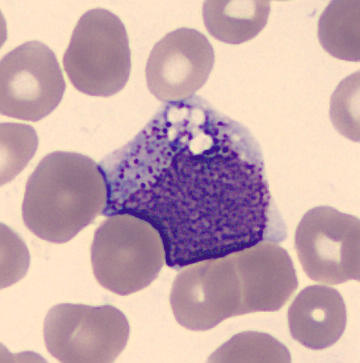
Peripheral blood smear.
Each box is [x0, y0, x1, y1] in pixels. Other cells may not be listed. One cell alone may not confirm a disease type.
Promyelocyte: [99, 92, 278, 272]